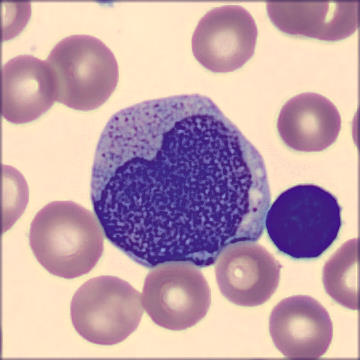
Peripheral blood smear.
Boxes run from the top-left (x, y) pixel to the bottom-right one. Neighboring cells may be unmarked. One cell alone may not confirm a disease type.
(86, 92) to (270, 271): acute promyelocytic leukemia (AML-M3) cell